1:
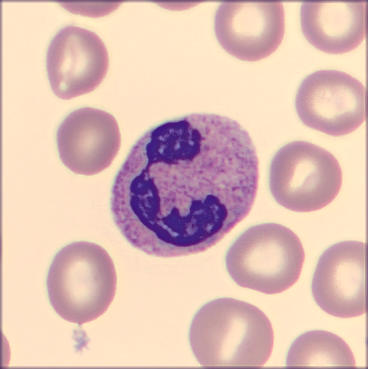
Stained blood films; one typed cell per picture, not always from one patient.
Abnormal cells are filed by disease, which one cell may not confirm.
Neutrophil.
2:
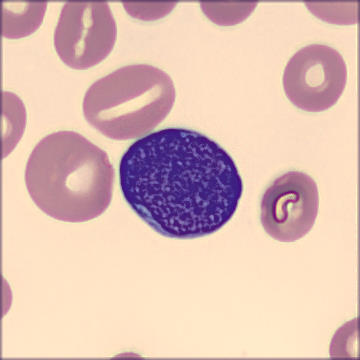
Lymphoblast.
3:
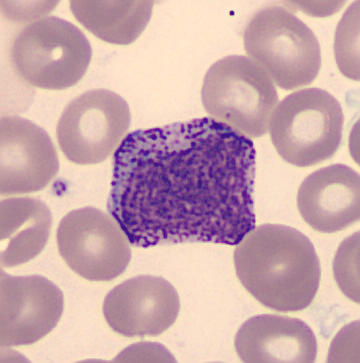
Myelocyte.
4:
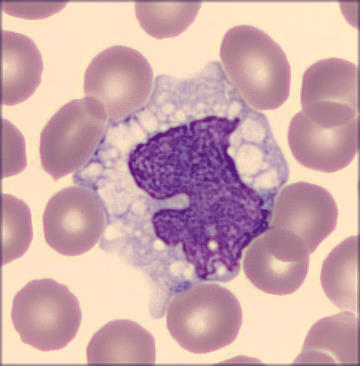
Monocyte.
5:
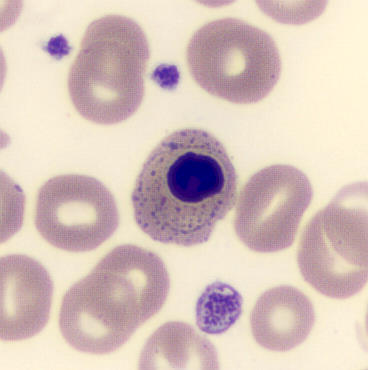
Erythroblast.
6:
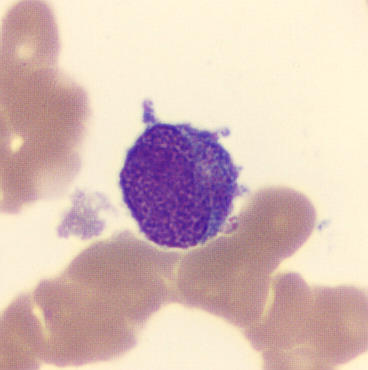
Acute promyelocytic leukemia (AML-M3) cell.